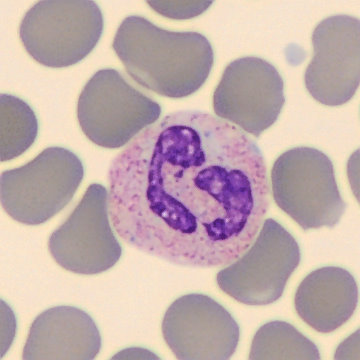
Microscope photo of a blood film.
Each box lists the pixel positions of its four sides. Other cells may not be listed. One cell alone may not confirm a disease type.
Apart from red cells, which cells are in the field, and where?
Neutrophil: left=104, top=105, right=272, bottom=270